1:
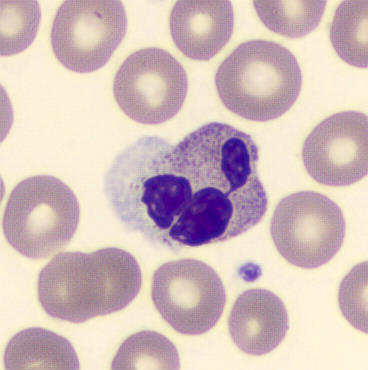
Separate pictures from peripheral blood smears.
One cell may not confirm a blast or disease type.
Neutrophil.
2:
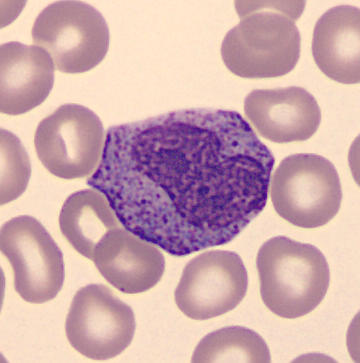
Metamyelocyte.
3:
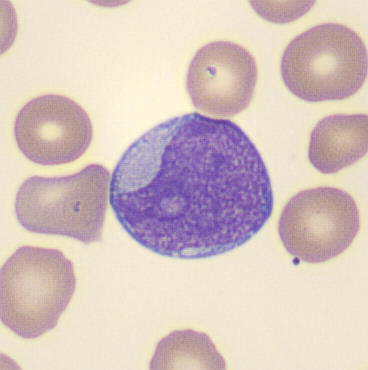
Undifferentiated blast.
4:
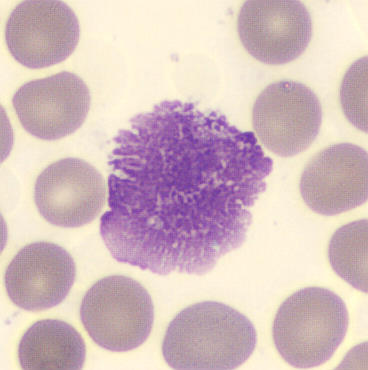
Lysed cell.